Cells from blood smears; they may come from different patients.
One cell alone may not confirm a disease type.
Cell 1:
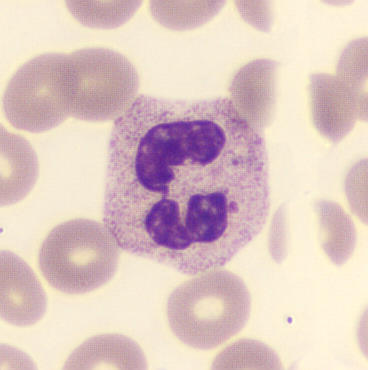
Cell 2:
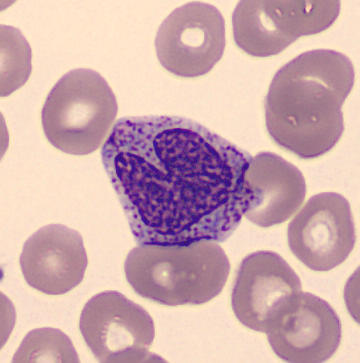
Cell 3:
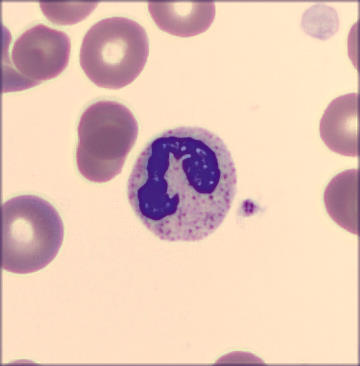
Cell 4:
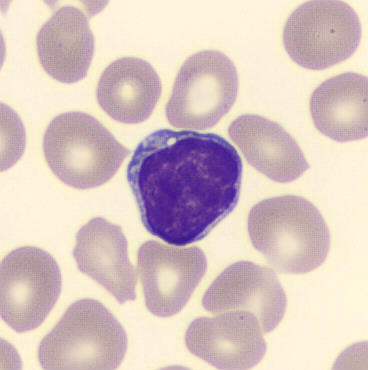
Cell 1: neutrophil
Cell 2: metamyelocyte
Cell 3: neutrophil
Cell 4: chronic lymphocytic leukemia cell